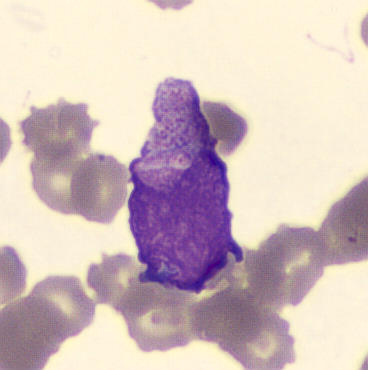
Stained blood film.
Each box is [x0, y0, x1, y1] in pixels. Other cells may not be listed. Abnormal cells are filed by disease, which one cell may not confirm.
[124, 77, 238, 249]: acute promyelocytic leukemia (AML-M3) cell